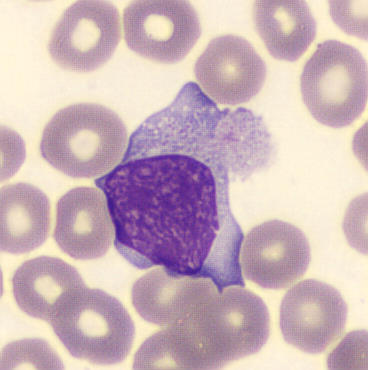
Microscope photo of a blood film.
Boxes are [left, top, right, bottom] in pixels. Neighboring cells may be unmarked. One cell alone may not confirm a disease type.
Hyperbasophilic/activated lymphocyte: [98, 85, 274, 287]